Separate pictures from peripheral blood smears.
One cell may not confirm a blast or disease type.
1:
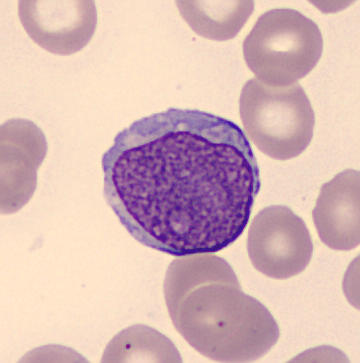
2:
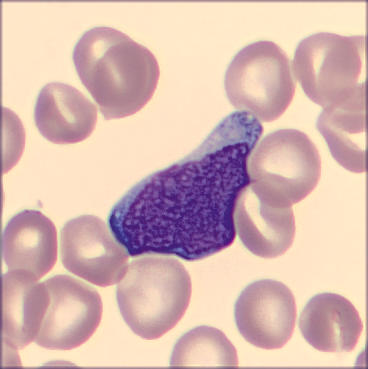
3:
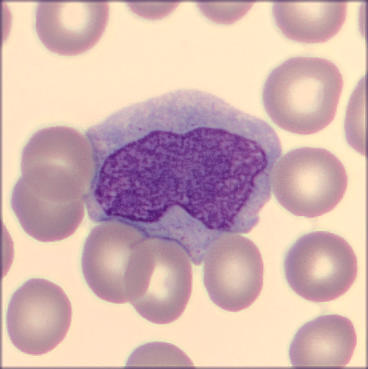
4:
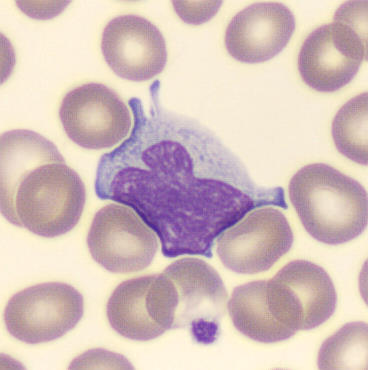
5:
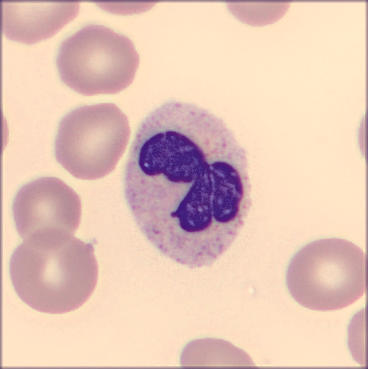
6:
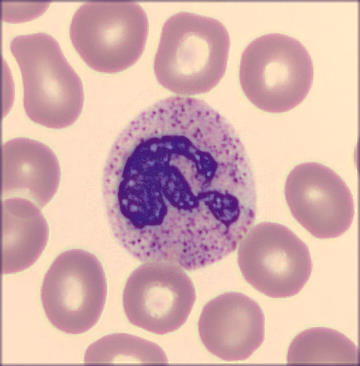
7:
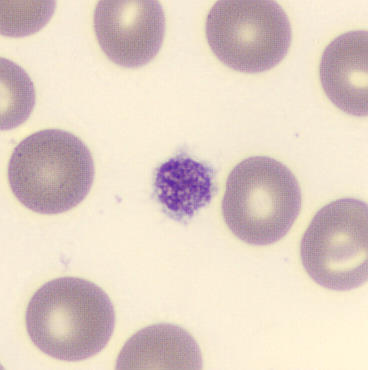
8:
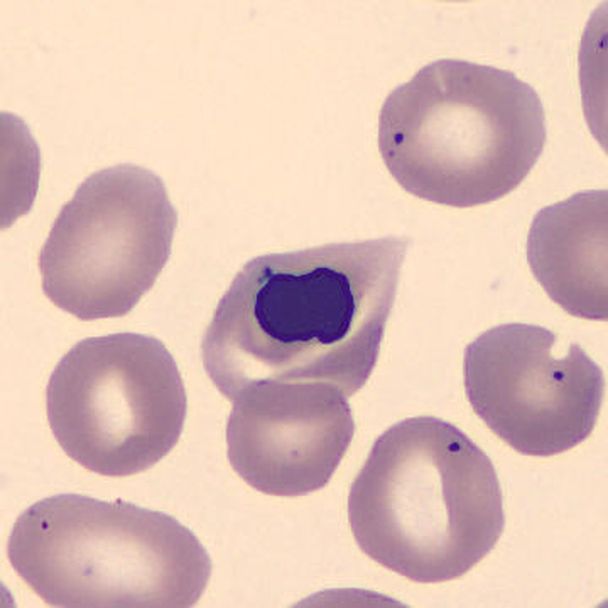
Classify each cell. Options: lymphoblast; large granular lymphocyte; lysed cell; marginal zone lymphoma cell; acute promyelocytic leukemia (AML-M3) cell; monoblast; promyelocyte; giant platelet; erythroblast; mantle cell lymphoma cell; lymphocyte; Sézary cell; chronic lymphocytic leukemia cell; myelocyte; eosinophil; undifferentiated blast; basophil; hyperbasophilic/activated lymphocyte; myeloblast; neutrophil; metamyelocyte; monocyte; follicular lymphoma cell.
1: mantle cell lymphoma cell
2: lymphoblast
3: monocyte
4: hyperbasophilic/activated lymphocyte
5: neutrophil
6: neutrophil
7: giant platelet
8: erythroblast